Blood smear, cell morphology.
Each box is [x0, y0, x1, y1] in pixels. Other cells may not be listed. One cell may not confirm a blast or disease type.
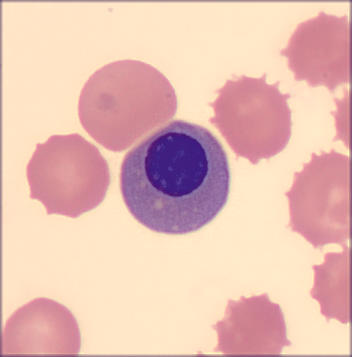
Erythroblast: [121, 117, 231, 235]